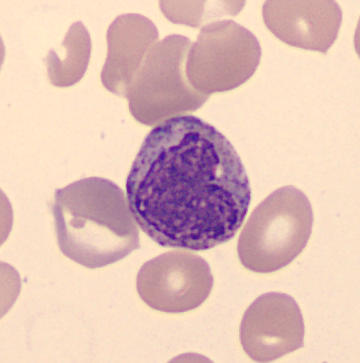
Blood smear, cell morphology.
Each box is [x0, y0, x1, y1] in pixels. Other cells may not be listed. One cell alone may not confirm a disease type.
Metamyelocyte: [123, 114, 253, 253]